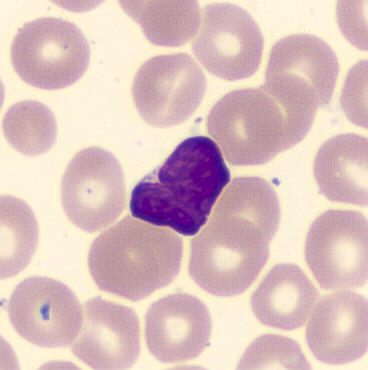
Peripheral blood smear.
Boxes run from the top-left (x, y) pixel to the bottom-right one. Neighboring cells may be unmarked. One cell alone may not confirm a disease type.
(128, 133) to (231, 236): follicular lymphoma cell